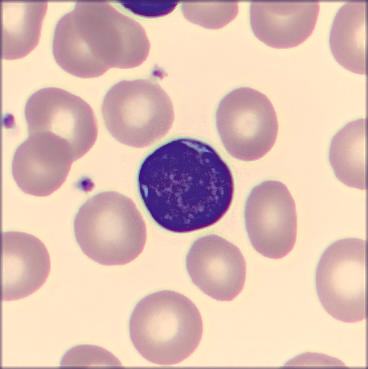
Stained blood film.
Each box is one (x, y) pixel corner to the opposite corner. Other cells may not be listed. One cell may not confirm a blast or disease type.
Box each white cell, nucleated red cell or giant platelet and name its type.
Chronic lymphocytic leukemia cell: (135, 135) to (234, 233)